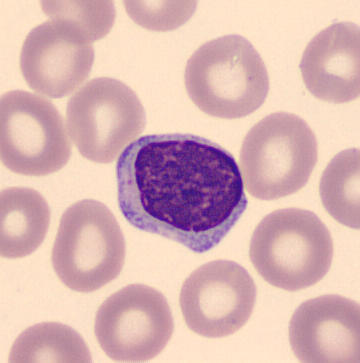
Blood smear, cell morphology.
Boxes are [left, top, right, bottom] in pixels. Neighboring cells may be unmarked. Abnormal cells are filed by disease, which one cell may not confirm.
Chronic lymphocytic leukemia cell: [116, 130, 246, 253]